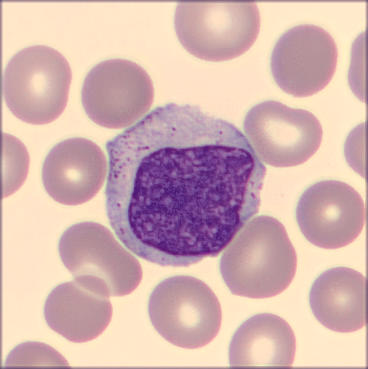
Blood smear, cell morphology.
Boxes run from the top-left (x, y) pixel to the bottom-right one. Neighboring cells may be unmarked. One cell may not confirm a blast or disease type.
(102, 102) to (263, 268): large granular lymphocyte